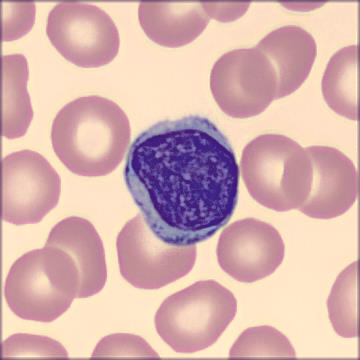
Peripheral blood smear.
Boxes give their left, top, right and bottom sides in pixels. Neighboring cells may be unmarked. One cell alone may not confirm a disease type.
Chronic lymphocytic leukemia cell: left=123, top=114, right=240, bottom=245